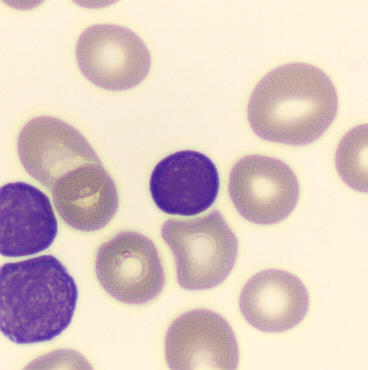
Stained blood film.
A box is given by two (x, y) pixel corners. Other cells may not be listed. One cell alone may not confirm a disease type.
Follicular lymphoma cell: (146, 144)-(220, 216)